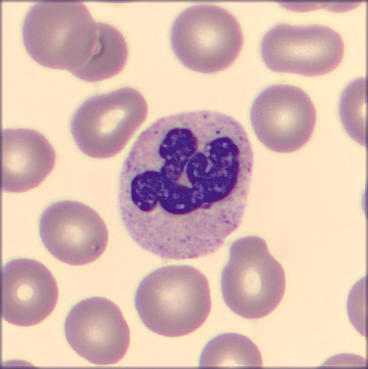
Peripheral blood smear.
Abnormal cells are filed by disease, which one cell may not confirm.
This is a neutrophil.